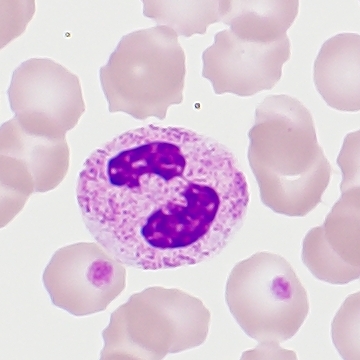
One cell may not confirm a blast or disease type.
Blood smear, cell morphology.
Neutrophil.